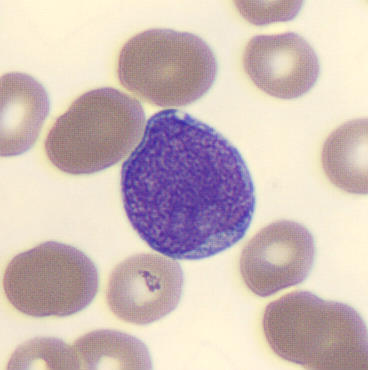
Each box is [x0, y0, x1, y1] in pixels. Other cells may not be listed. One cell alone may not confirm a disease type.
Microscope photo of a blood film.
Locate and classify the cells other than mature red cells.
Myeloblast: [116, 106, 260, 263]